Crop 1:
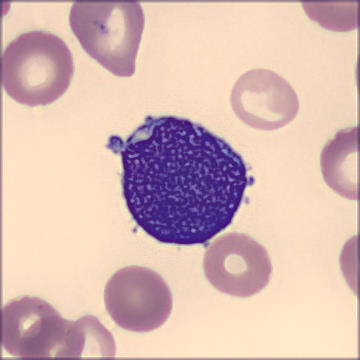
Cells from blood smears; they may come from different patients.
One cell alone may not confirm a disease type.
Undifferentiated blast.
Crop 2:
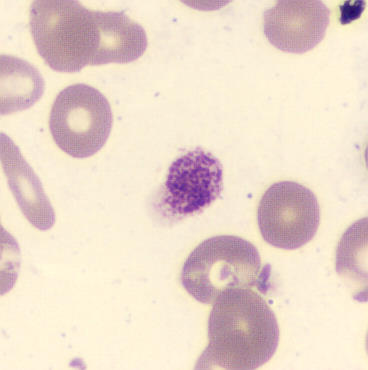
Giant platelet.
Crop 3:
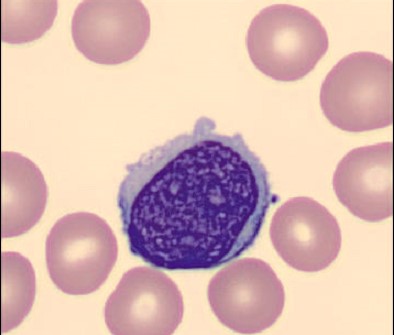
Mantle cell lymphoma cell.